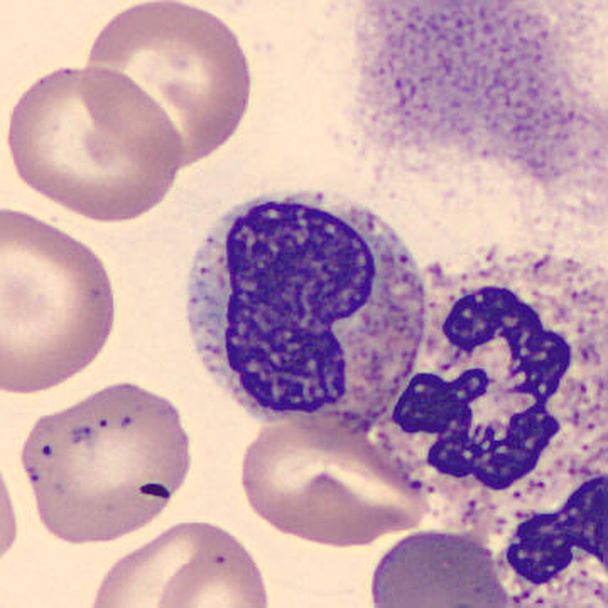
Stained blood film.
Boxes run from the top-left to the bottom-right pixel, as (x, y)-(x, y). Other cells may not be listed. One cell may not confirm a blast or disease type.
(184, 193)-(420, 439): metamyelocyte